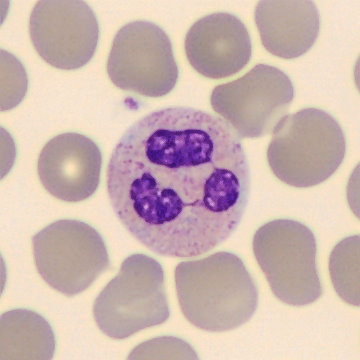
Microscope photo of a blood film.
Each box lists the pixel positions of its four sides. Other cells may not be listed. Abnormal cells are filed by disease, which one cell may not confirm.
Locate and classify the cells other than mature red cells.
Neutrophil: left=103, top=104, right=252, bottom=260